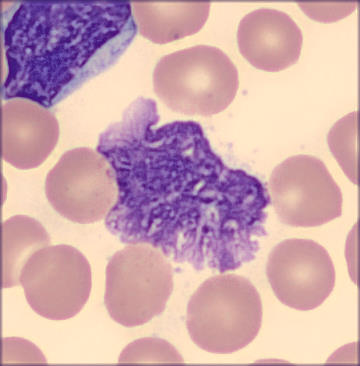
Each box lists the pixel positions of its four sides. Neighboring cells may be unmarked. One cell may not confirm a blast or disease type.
Blood smear, cell morphology.
left=94, top=102, right=270, bottom=277: lysed cell